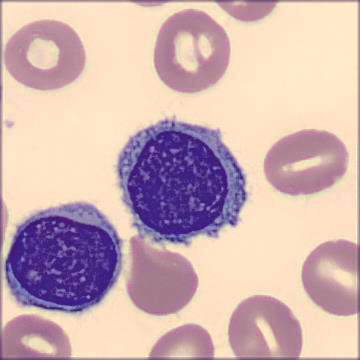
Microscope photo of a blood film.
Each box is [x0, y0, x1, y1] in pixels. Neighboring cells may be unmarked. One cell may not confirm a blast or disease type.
Lymphocyte: [5, 200, 123, 316]
Lymphocyte: [115, 116, 250, 246]